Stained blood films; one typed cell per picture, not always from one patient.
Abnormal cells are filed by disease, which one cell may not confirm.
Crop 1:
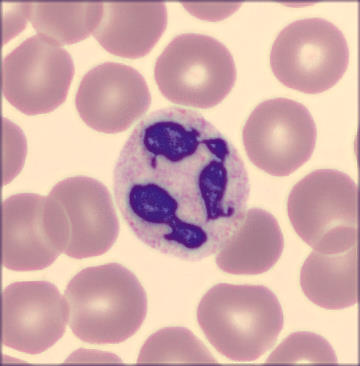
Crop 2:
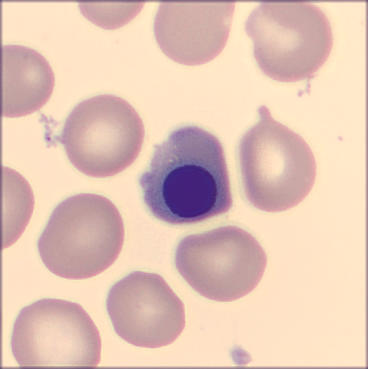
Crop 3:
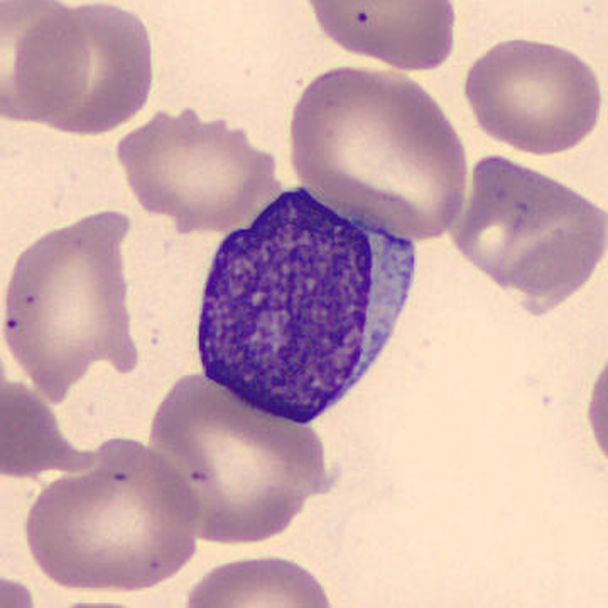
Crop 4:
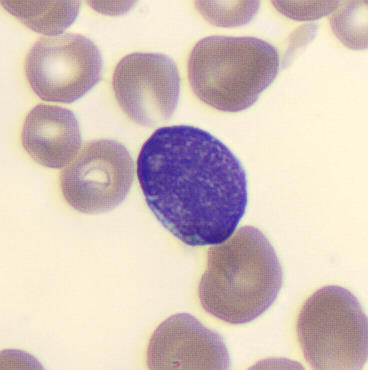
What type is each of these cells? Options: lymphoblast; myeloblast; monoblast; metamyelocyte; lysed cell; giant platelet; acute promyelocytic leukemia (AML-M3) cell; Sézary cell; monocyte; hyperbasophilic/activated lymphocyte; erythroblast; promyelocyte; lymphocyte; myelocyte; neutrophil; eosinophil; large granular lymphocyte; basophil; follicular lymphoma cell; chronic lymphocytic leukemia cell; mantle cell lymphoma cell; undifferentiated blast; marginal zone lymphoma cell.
Crop 1: neutrophil
Crop 2: erythroblast
Crop 3: myeloblast
Crop 4: undifferentiated blast